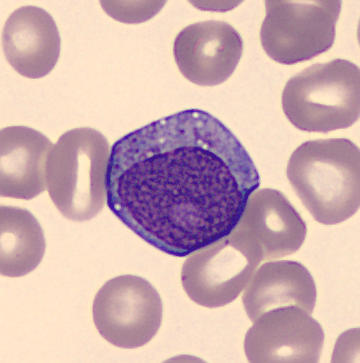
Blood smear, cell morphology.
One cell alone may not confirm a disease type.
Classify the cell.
This is a lymphoblast.